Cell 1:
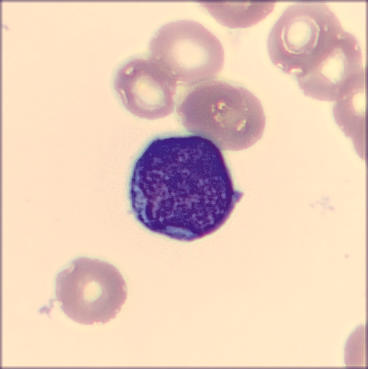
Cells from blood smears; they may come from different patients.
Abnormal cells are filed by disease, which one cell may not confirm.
Lymphoblast.
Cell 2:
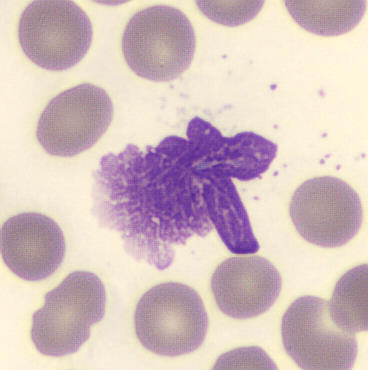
Lysed cell.
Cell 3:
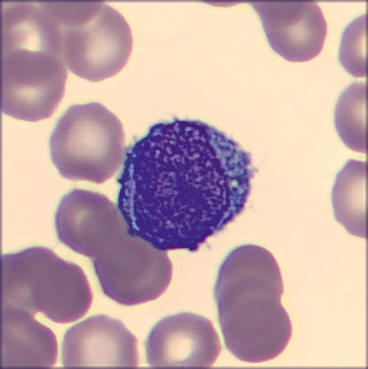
Lymphoblast.
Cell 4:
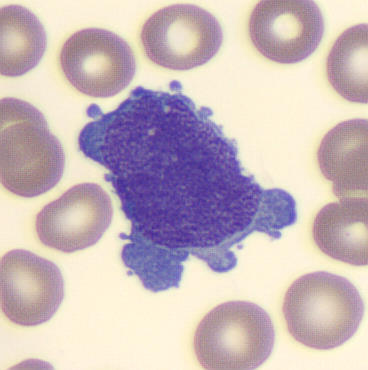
Undifferentiated blast.